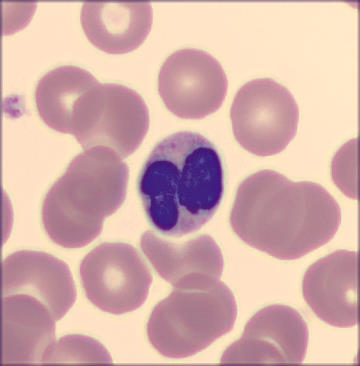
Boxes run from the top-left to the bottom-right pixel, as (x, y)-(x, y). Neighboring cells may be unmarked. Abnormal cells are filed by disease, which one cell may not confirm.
Microscope photo of a blood film.
(137, 129)-(225, 235): neutrophil